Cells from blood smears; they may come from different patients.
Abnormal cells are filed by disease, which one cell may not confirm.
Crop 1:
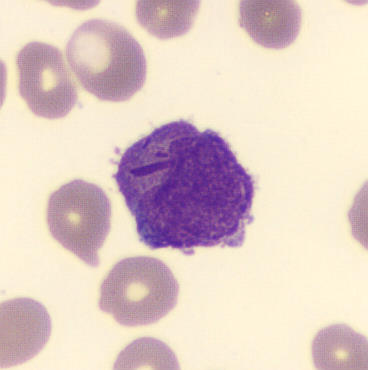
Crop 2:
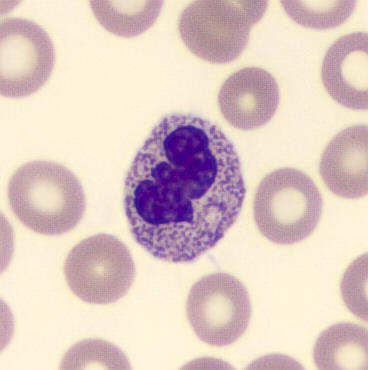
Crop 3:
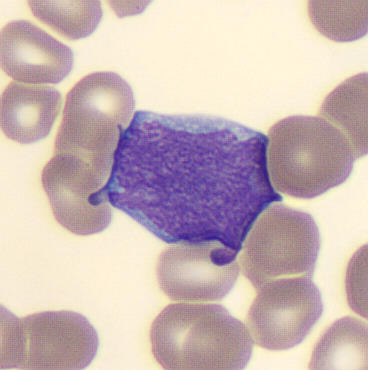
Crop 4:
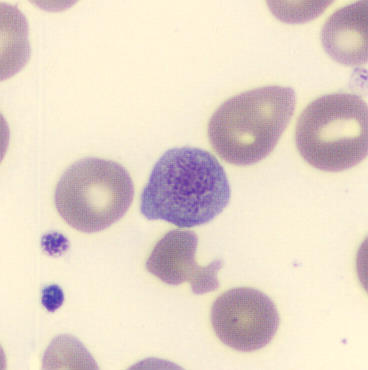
Crop 1: acute promyelocytic leukemia (AML-M3) cell
Crop 2: neutrophil
Crop 3: undifferentiated blast
Crop 4: giant platelet